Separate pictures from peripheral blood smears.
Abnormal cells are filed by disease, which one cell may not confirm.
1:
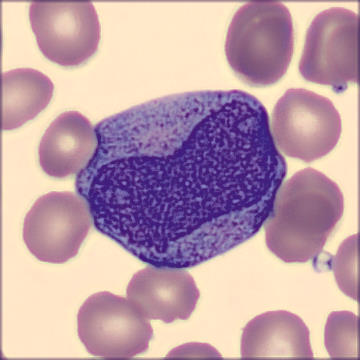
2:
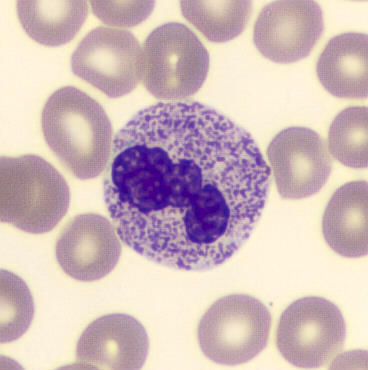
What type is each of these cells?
1: acute promyelocytic leukemia (AML-M3) cell
2: neutrophil